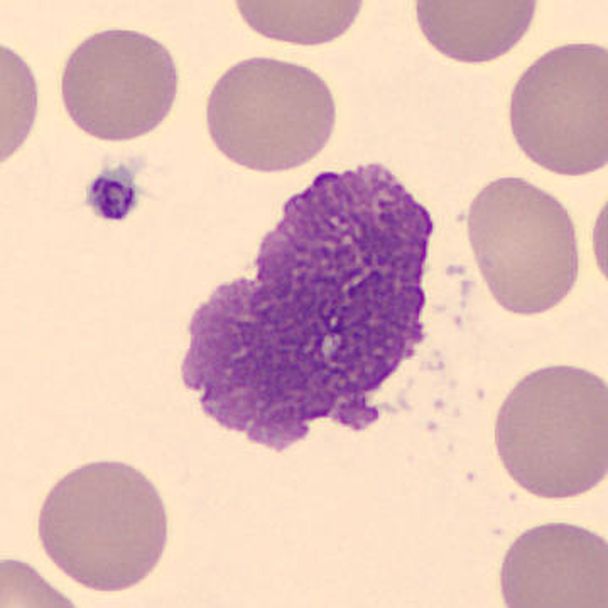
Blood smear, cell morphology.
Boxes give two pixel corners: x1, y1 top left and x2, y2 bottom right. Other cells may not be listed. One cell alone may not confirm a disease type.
Lysed cell: x1=184 y1=163 x2=434 y2=448